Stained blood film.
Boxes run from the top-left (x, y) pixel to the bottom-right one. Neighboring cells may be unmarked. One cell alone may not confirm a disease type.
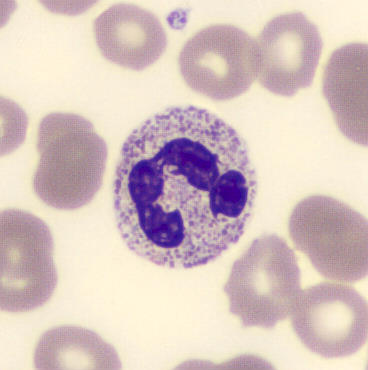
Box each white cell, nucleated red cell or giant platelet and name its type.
Neutrophil: (109, 104) to (258, 271)